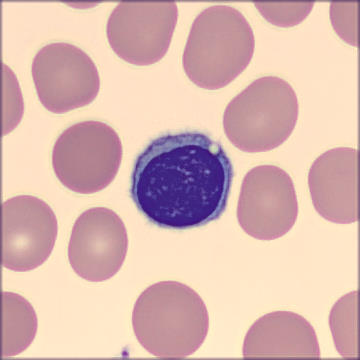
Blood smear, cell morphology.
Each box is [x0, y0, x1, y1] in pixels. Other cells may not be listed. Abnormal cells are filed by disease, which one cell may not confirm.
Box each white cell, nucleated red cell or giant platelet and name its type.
Chronic lymphocytic leukemia cell: [129, 127, 234, 230]